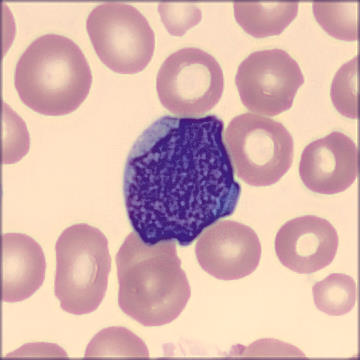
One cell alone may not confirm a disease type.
Peripheral blood smear.
Cell type: undifferentiated blast.